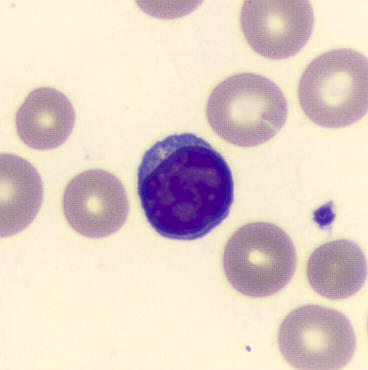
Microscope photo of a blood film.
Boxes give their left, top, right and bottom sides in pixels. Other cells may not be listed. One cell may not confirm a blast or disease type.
Lymphocyte: left=134, top=128, right=236, bottom=241